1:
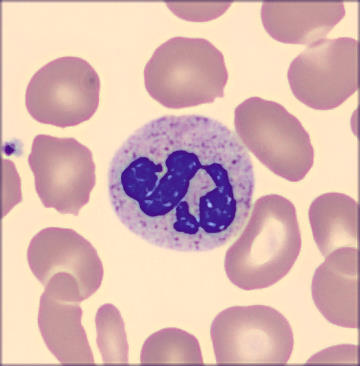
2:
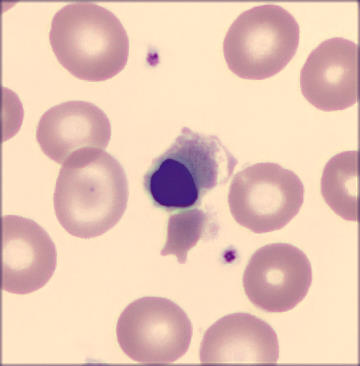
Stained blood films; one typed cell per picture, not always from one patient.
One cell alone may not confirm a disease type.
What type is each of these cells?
1: neutrophil
2: erythroblast